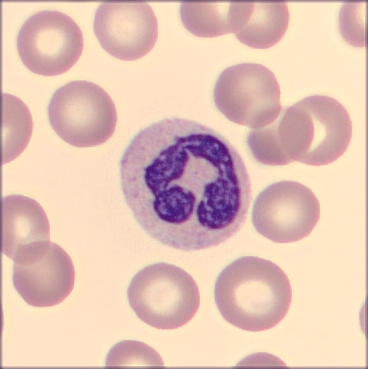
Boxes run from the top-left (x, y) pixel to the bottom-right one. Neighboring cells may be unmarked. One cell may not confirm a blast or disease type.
Peripheral blood smear.
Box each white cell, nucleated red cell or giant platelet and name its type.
Neutrophil: (119, 115) to (252, 251)